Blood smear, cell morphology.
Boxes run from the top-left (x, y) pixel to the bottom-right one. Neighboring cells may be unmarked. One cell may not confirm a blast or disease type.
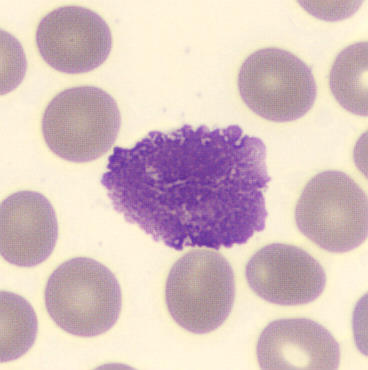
(100, 119) to (271, 254): lysed cell